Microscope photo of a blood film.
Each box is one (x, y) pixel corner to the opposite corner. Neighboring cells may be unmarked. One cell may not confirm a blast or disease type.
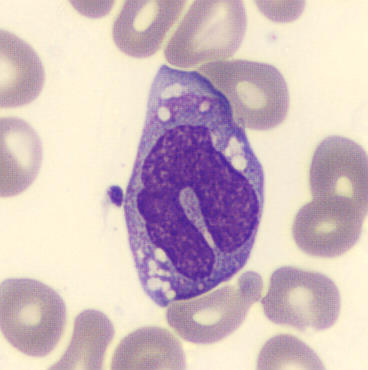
Monocyte: (120, 61) to (267, 312)